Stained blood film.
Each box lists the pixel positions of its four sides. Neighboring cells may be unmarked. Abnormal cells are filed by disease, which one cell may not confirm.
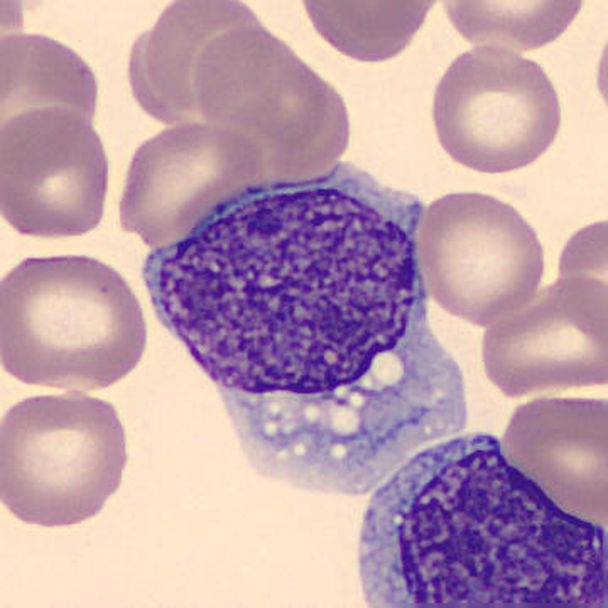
left=142, top=153, right=461, bottom=501: monoblast
left=344, top=388, right=584, bottom=608: monoblast